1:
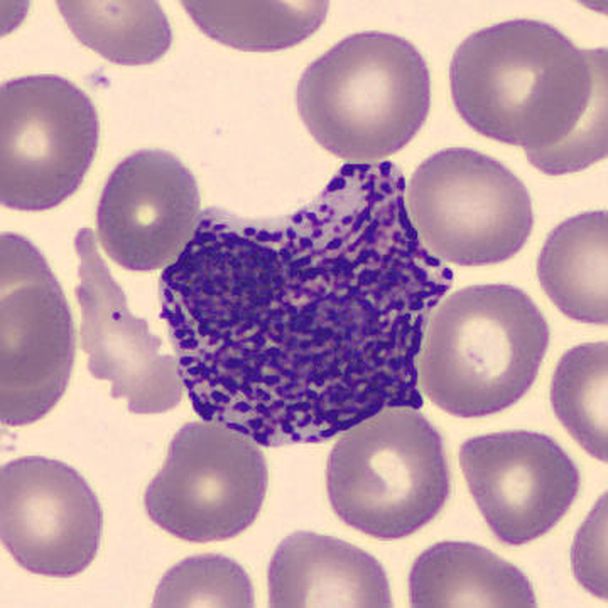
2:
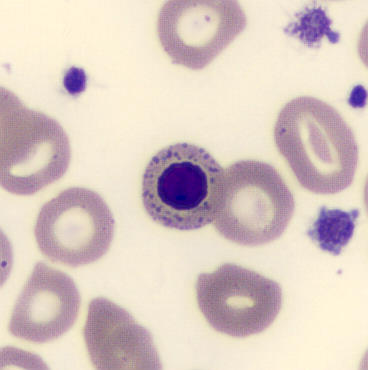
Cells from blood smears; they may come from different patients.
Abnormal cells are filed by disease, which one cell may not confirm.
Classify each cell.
1: basophil
2: erythroblast